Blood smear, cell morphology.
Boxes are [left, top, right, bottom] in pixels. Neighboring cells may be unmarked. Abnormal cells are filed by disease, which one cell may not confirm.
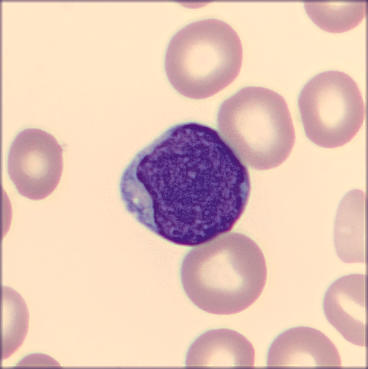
Lymphoblast: [118, 119, 252, 246]